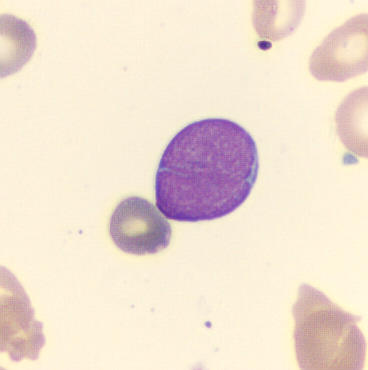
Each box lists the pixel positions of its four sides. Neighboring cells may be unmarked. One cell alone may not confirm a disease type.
Blood smear, cell morphology.
Lymphoblast: left=152, top=115, right=262, bottom=224